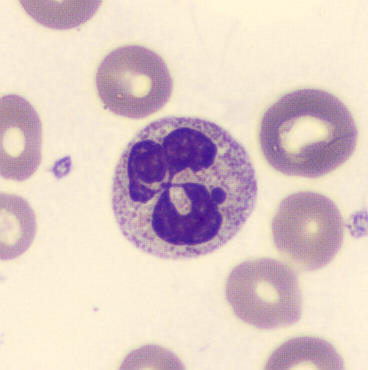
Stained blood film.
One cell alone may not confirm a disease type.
The cell is a neutrophil.